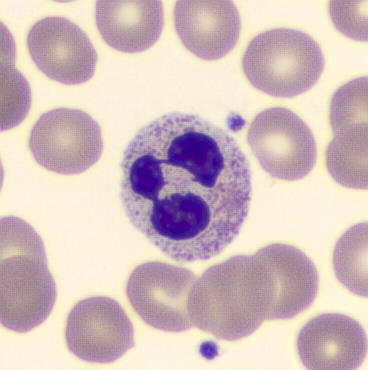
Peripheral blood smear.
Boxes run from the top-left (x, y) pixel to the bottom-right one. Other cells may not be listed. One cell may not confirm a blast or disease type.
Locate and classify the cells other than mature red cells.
Neutrophil: (118, 110) to (255, 264)